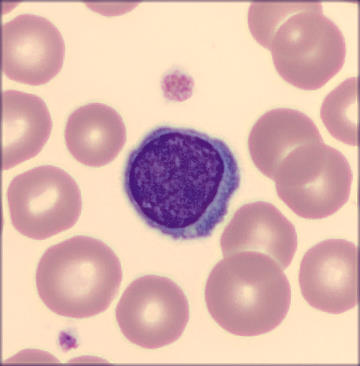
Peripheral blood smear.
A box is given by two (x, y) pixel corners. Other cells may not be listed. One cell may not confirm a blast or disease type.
Lymphocyte: (122, 124)-(240, 241)